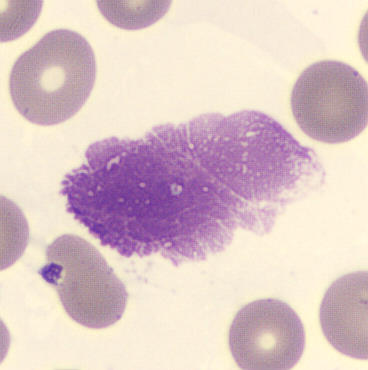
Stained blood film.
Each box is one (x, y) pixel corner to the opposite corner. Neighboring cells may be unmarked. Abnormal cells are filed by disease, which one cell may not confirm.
Lysed cell: (62, 111) to (325, 264)